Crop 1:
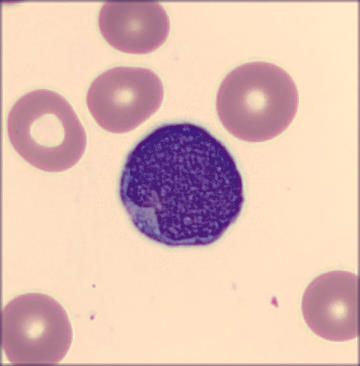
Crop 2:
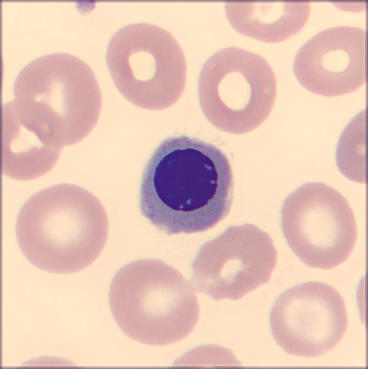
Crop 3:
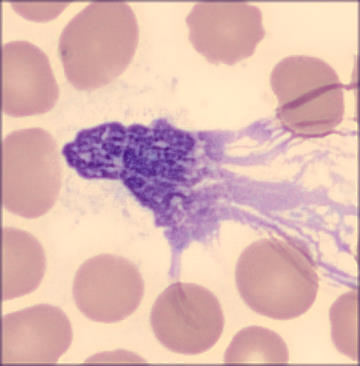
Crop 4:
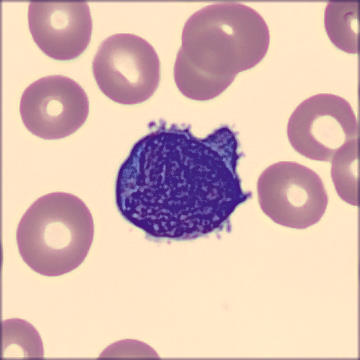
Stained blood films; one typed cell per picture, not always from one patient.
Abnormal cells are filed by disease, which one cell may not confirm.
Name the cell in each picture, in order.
Crop 1: lymphoblast
Crop 2: erythroblast
Crop 3: lysed cell
Crop 4: acute promyelocytic leukemia (AML-M3) cell